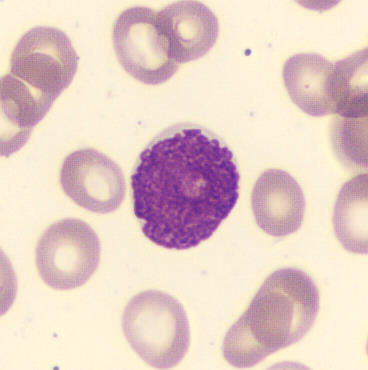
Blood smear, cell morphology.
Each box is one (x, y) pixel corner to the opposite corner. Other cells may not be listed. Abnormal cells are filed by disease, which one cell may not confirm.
Lymphoblast: (127, 120) to (243, 252)